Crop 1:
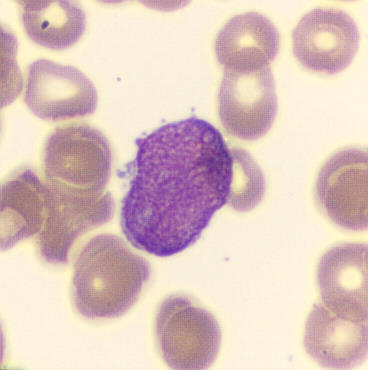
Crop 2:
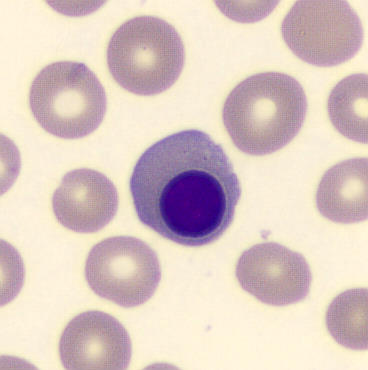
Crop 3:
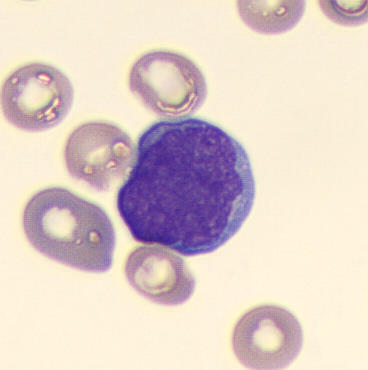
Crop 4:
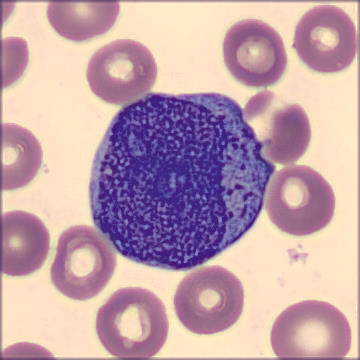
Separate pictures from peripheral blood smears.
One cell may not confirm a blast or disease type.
Crop 1: acute promyelocytic leukemia (AML-M3) cell
Crop 2: erythroblast
Crop 3: acute promyelocytic leukemia (AML-M3) cell
Crop 4: acute promyelocytic leukemia (AML-M3) cell